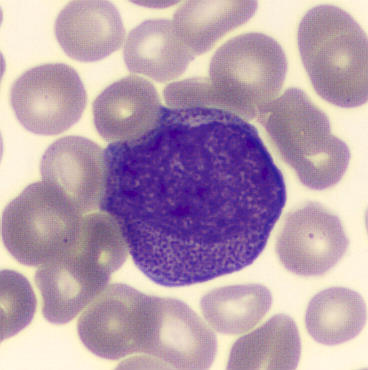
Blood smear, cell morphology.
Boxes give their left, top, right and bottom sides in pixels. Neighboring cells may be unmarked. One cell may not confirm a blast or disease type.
Promyelocyte: left=99, top=86, right=287, bottom=289